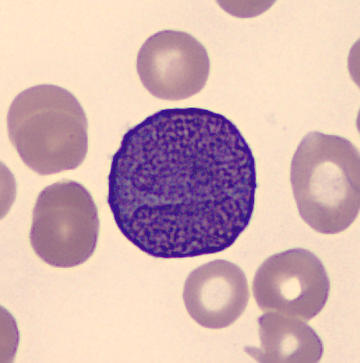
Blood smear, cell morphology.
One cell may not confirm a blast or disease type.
Classified as an acute promyelocytic leukemia (AML-M3) cell.